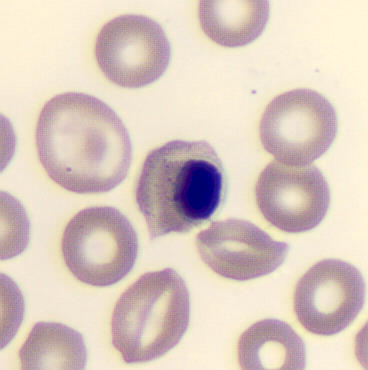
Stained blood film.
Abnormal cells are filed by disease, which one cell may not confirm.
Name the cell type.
The cell is an erythroblast.